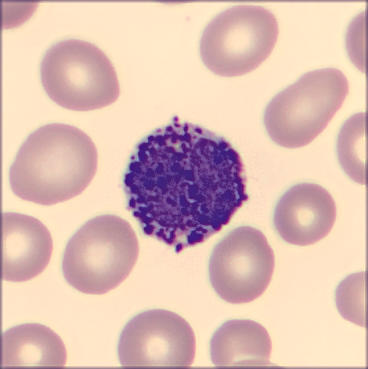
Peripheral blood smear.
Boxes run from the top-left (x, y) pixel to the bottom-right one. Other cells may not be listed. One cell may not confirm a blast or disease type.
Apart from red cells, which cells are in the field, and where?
Basophil: (119, 118) to (248, 249)